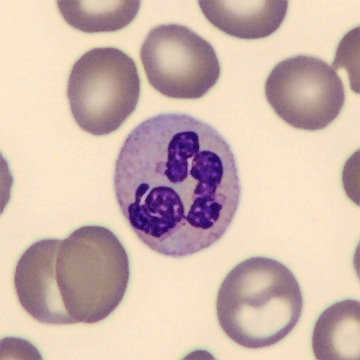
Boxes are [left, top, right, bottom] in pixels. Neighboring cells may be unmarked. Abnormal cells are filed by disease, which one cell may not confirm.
Blood smear, cell morphology.
Neutrophil: [109, 111, 243, 260]